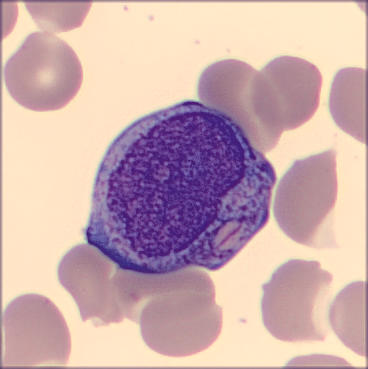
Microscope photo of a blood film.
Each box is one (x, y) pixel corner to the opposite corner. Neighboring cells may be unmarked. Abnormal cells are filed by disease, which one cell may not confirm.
(83, 98) to (275, 278): myeloblast